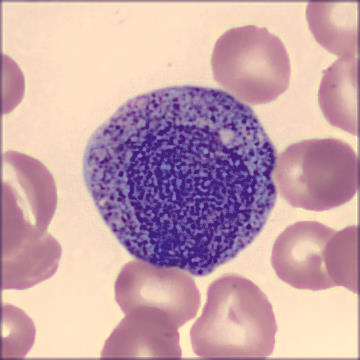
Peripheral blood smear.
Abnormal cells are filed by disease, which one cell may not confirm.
The cell is a promyelocyte.